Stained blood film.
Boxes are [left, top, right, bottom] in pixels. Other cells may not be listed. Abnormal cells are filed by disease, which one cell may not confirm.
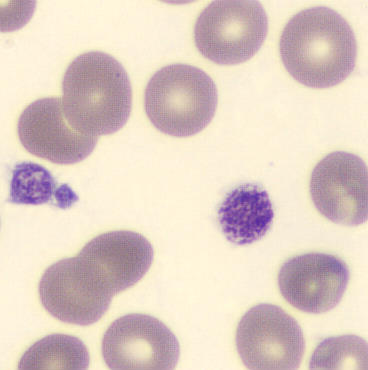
[191, 169, 290, 251]: giant platelet